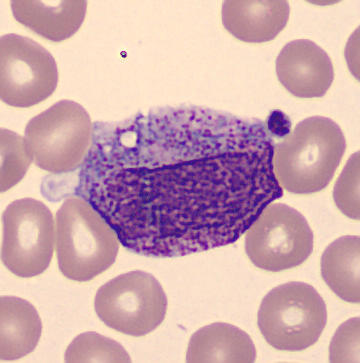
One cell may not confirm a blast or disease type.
Peripheral blood smear.
This is a promyelocyte.